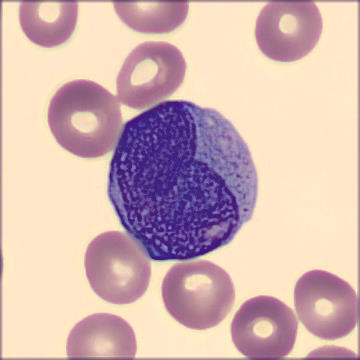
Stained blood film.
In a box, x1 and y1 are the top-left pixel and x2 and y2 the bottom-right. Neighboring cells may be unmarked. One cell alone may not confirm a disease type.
Acute promyelocytic leukemia (AML-M3) cell: x1=106 y1=98 x2=259 y2=262